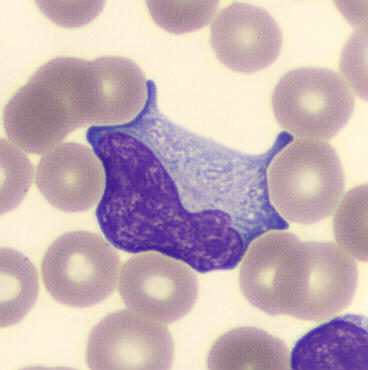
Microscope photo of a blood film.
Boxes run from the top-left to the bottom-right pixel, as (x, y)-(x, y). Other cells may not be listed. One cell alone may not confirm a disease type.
(89, 103)-(284, 277): hyperbasophilic/activated lymphocyte